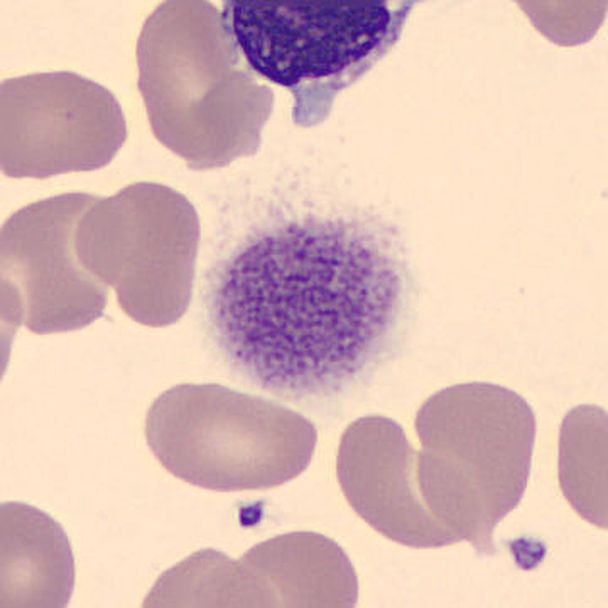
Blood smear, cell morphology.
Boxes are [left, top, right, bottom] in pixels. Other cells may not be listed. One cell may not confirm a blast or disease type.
Giant platelet: [207, 208, 413, 403]